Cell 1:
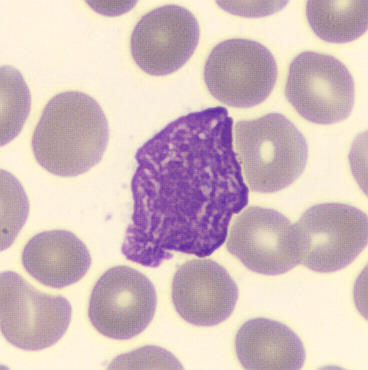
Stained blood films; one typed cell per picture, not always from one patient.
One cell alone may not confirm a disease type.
Lysed cell.
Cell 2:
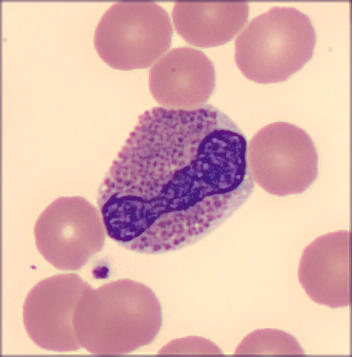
Eosinophil.